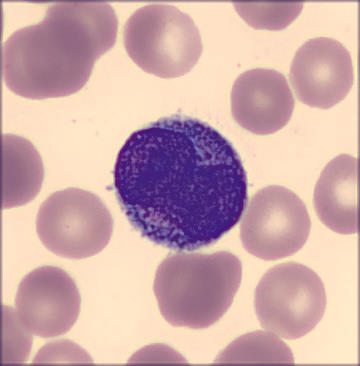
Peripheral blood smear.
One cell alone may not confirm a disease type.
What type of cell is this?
This is an acute promyelocytic leukemia (AML-M3) cell.